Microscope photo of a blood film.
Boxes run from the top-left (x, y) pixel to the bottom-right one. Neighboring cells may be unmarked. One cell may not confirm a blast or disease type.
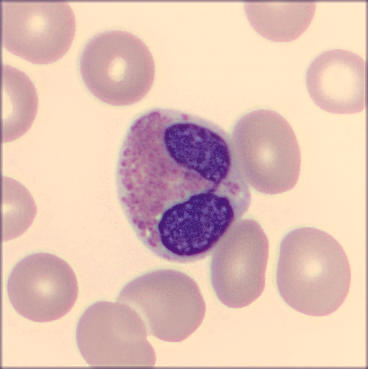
(113, 106) to (249, 262): eosinophil